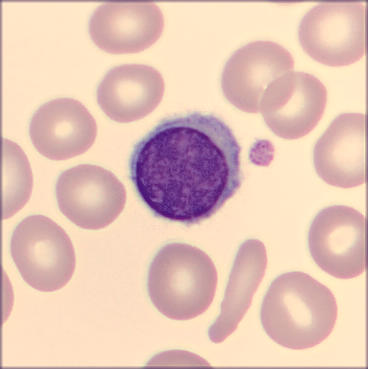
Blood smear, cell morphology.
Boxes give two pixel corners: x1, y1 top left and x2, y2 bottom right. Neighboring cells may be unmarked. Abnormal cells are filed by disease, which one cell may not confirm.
Marginal zone lymphoma cell: x1=127 y1=110 x2=243 y2=224